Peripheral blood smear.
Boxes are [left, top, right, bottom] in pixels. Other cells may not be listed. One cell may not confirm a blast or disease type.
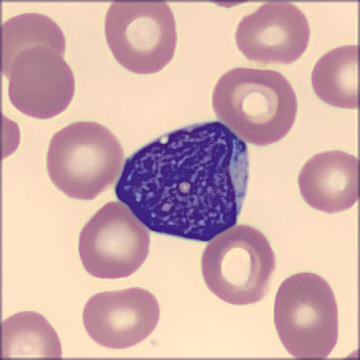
Undifferentiated blast: [116, 118, 253, 243]